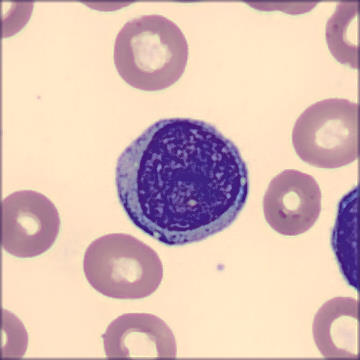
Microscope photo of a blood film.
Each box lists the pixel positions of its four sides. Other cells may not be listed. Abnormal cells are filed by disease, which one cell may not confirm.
Lymphocyte: left=114, top=117, right=252, bottom=250